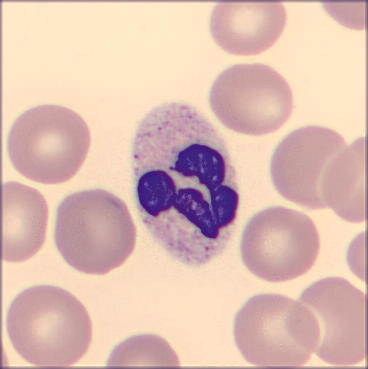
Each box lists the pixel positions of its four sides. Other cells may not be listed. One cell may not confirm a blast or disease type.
Stained blood film.
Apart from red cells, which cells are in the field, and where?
Neutrophil: left=130, top=101, right=241, bottom=268